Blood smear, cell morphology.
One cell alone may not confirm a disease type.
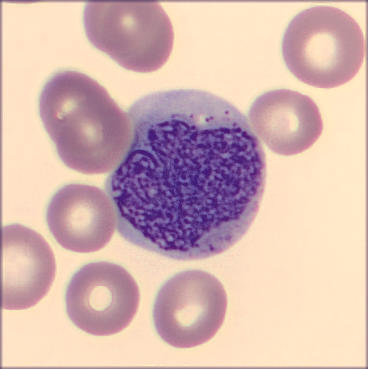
This is a monocyte.